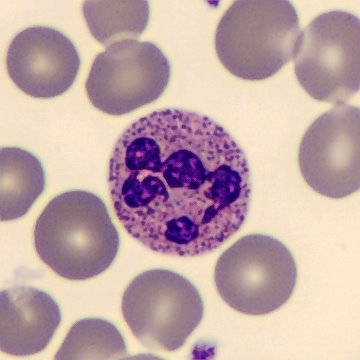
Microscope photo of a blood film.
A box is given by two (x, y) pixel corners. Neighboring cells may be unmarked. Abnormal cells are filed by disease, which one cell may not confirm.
(104, 105)-(254, 259): neutrophil